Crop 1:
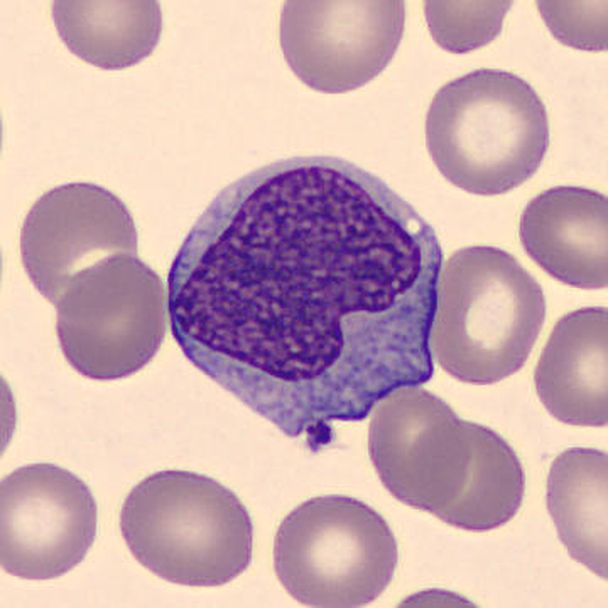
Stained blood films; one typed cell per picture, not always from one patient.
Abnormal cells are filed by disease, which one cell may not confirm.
Hyperbasophilic/activated lymphocyte.
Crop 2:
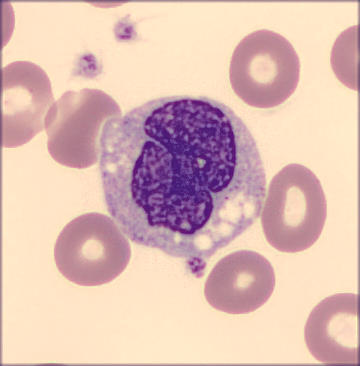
Monocyte.